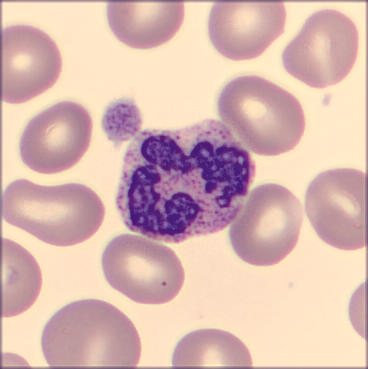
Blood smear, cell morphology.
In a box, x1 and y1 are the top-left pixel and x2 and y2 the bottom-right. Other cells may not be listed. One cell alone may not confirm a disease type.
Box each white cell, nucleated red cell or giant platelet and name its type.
Neutrophil: x1=117 y1=118 x2=254 y2=245